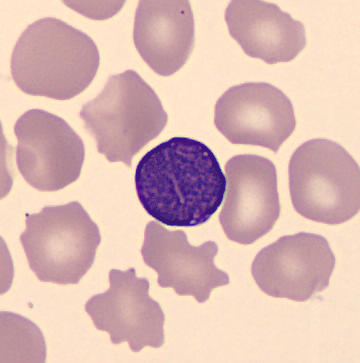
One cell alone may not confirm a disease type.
Stained blood film.
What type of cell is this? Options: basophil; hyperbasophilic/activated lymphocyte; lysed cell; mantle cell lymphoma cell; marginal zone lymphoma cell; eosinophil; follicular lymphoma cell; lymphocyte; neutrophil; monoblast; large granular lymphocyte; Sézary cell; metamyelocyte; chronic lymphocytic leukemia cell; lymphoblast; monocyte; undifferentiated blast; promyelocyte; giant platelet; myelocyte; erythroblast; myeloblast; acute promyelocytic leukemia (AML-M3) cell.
Follicular lymphoma cell.